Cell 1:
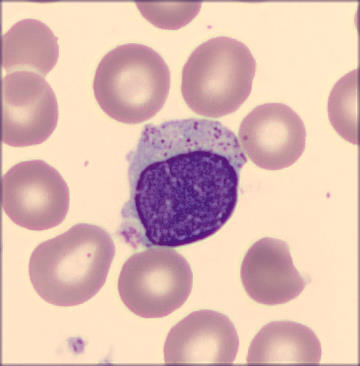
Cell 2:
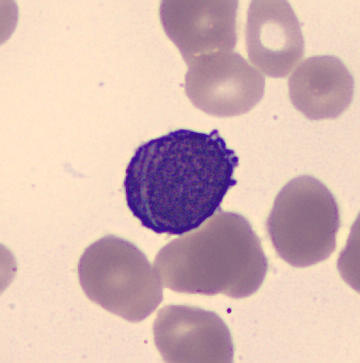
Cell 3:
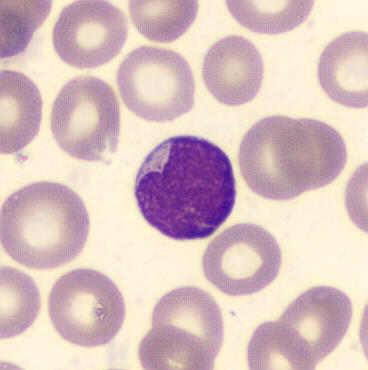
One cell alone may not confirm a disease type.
Cells from blood smears; they may come from different patients.
Cell 1: large granular lymphocyte
Cell 2: acute promyelocytic leukemia (AML-M3) cell
Cell 3: mantle cell lymphoma cell